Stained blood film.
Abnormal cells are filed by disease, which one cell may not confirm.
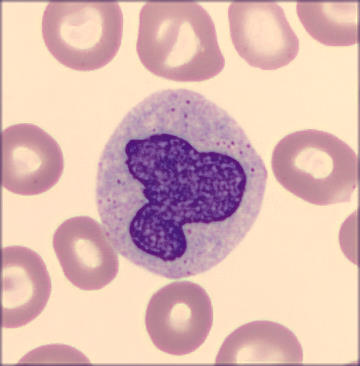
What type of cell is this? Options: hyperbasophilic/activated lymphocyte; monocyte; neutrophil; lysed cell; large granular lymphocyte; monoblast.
Monocyte.